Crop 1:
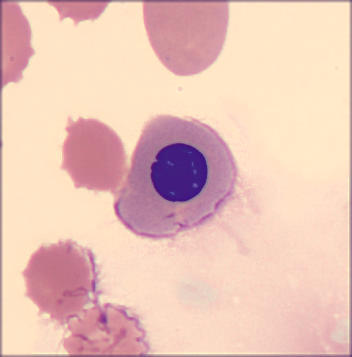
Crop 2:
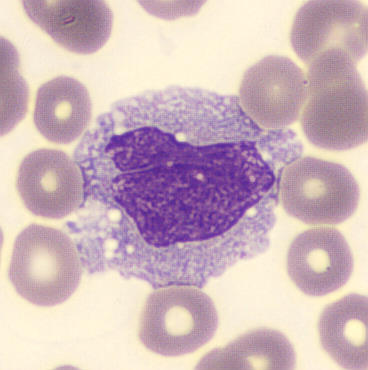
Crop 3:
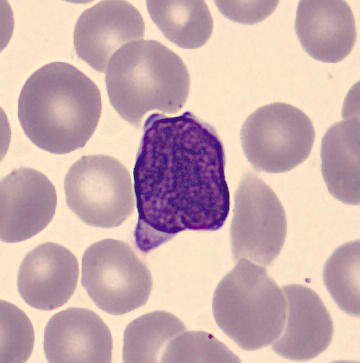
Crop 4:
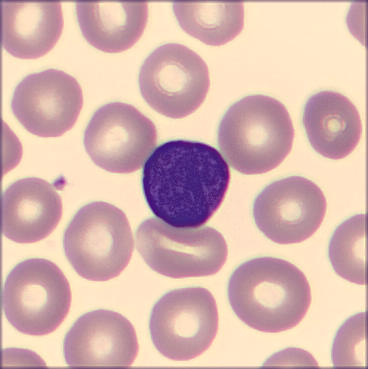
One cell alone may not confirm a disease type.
Cells from blood smears; they may come from different patients.
Crop 1: erythroblast
Crop 2: monocyte
Crop 3: Sézary cell
Crop 4: follicular lymphoma cell